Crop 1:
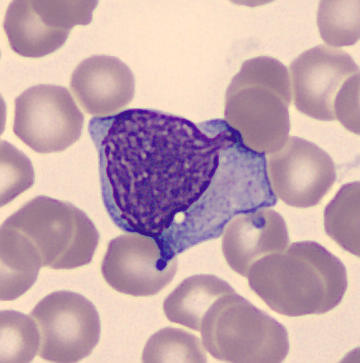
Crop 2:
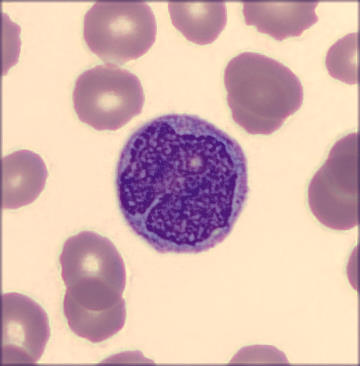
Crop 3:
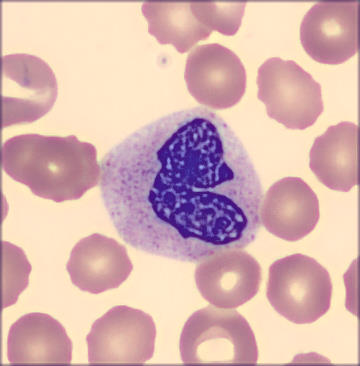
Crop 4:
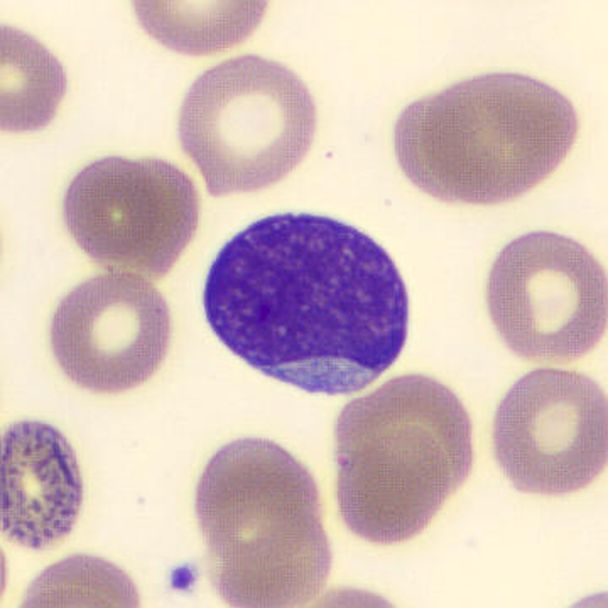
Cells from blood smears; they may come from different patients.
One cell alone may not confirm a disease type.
Crop 1: hyperbasophilic/activated lymphocyte
Crop 2: monocyte
Crop 3: neutrophil
Crop 4: undifferentiated blast